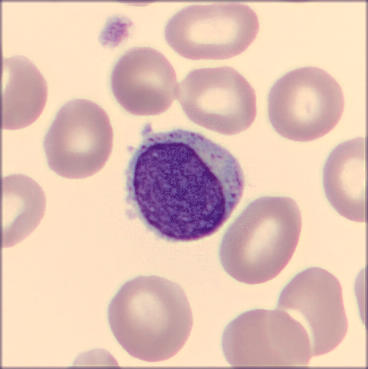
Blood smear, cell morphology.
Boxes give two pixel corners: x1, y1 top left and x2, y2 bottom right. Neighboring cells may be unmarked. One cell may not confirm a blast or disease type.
Large granular lymphocyte: x1=125 y1=127 x2=244 y2=241